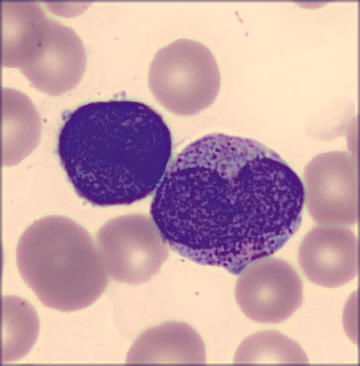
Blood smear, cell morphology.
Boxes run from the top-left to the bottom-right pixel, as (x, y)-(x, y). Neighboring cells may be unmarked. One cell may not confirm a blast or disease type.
Acute promyelocytic leukemia (AML-M3) cell: (55, 96)-(172, 207)
Acute promyelocytic leukemia (AML-M3) cell: (150, 132)-(304, 274)